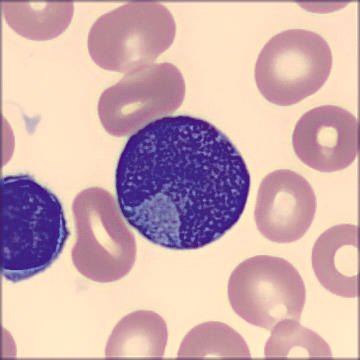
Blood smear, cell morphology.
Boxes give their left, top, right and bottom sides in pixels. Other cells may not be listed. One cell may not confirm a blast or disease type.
Undifferentiated blast: left=113, top=113, right=253, bottom=253